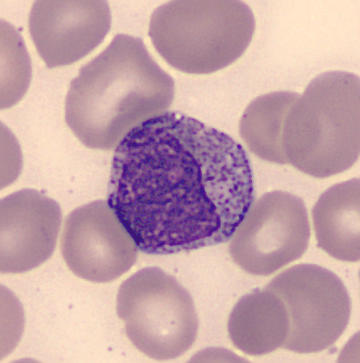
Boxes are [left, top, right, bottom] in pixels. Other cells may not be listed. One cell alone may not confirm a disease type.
Stained blood film.
[103, 108, 253, 257]: myelocyte